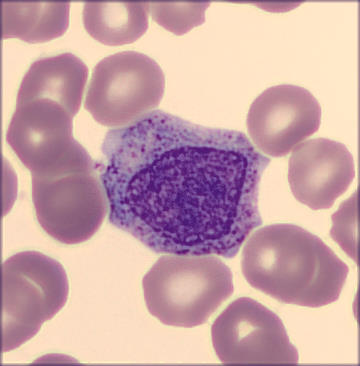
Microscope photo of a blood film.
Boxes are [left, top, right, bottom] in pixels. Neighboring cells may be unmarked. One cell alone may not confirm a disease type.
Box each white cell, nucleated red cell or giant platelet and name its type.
Myelocyte: [100, 108, 265, 257]